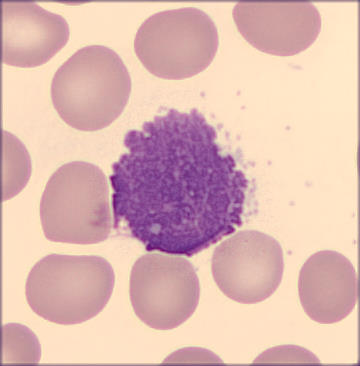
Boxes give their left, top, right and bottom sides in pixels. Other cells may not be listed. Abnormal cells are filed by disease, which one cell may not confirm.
Stained blood film.
Lysed cell: left=109, top=105, right=249, bottom=258